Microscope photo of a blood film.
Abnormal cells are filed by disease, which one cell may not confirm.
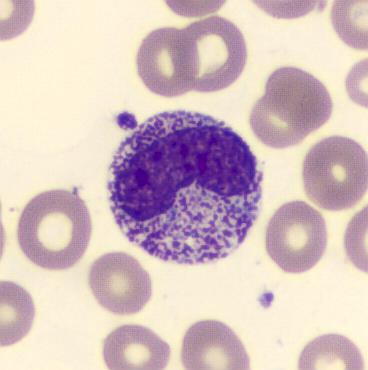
Metamyelocyte.